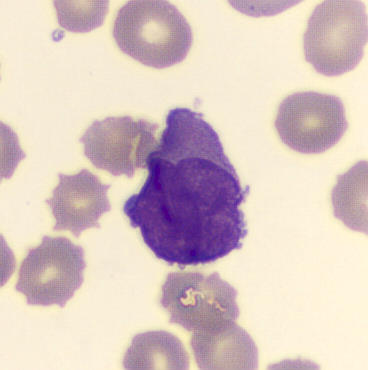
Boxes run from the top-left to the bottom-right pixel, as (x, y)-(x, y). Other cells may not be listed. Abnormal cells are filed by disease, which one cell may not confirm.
Microscope photo of a blood film.
(124, 107)-(251, 269): acute promyelocytic leukemia (AML-M3) cell